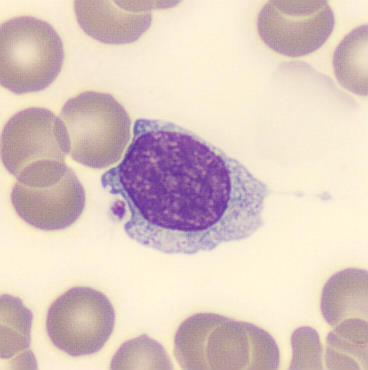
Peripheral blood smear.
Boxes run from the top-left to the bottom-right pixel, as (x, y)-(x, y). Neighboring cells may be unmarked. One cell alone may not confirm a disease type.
(99, 116)-(268, 259): large granular lymphocyte